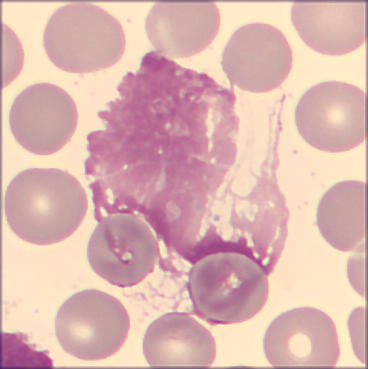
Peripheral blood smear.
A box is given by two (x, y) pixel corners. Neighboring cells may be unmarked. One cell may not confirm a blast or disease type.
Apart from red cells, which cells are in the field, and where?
Lysed cell: (86, 55)-(236, 261)